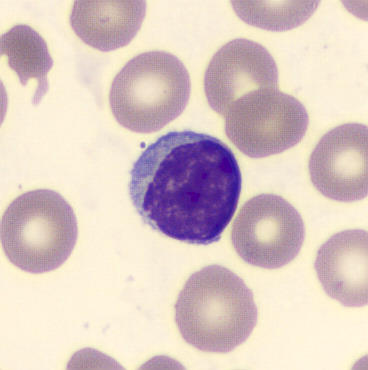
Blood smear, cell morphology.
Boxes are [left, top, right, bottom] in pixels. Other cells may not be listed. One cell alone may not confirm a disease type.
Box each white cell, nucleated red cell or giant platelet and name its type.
Chronic lymphocytic leukemia cell: [127, 126, 243, 246]